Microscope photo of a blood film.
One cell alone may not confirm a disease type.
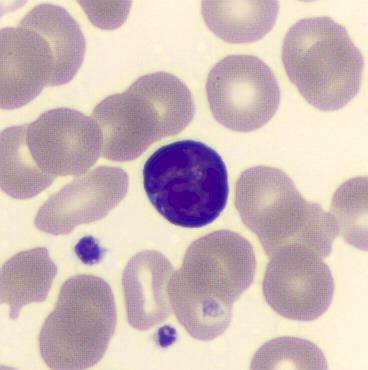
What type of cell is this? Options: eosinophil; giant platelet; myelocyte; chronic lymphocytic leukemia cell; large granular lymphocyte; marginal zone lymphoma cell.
Chronic lymphocytic leukemia cell.